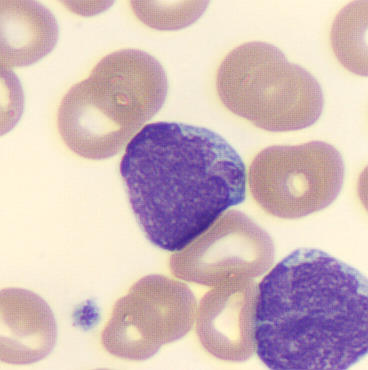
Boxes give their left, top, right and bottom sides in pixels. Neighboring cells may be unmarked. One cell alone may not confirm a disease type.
Stained blood film.
Lymphoblast: left=119, top=116, right=247, bottom=254
Lymphoblast: left=243, top=243, right=368, bottom=370